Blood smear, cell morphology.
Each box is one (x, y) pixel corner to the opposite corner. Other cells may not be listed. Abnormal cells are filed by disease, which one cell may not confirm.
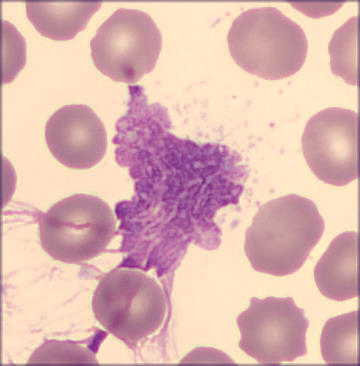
(110, 97) to (246, 276): lysed cell